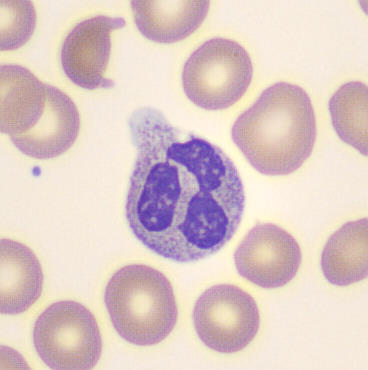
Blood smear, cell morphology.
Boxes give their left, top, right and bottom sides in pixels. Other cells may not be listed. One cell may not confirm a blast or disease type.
left=123, top=116, right=248, bottom=266: neutrophil